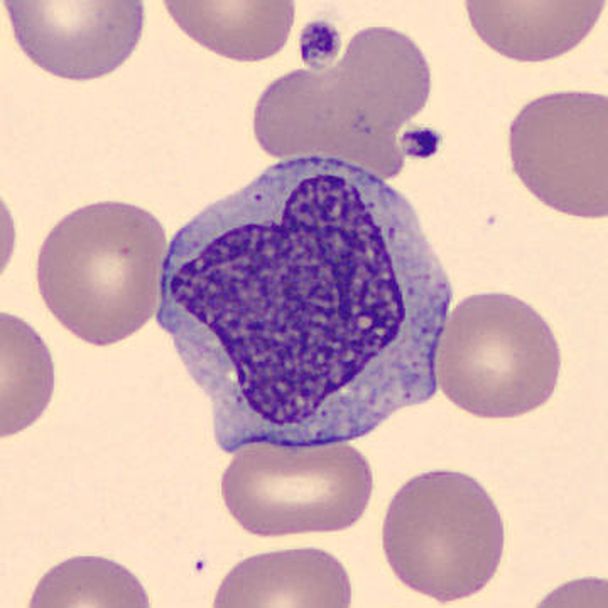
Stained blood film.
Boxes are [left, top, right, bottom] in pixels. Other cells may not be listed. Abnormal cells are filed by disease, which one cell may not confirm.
Monocyte: [155, 154, 444, 461]